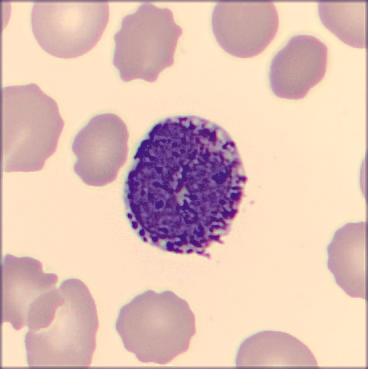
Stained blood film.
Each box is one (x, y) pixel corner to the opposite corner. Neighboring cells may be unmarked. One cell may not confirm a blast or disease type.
Basophil: (122, 113) to (248, 259)